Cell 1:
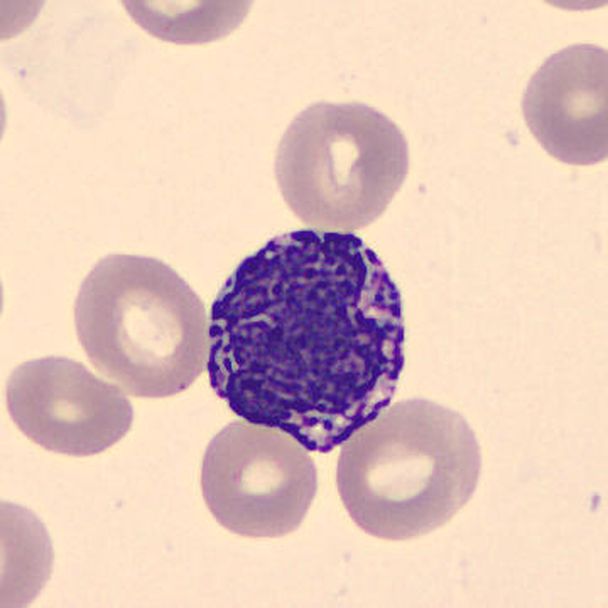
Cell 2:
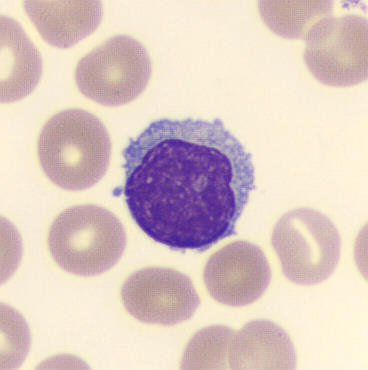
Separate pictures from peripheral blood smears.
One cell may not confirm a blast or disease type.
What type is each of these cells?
Cell 1: basophil
Cell 2: marginal zone lymphoma cell